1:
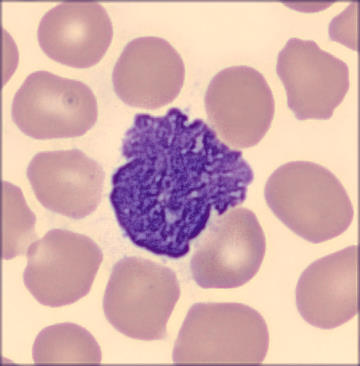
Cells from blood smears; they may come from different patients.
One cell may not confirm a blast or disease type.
Lysed cell.
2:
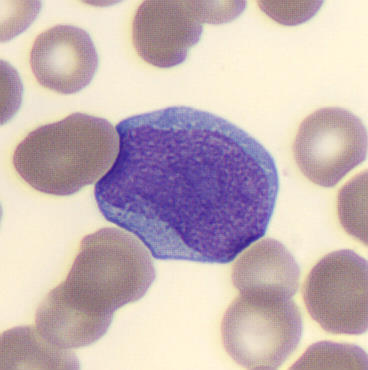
Undifferentiated blast.
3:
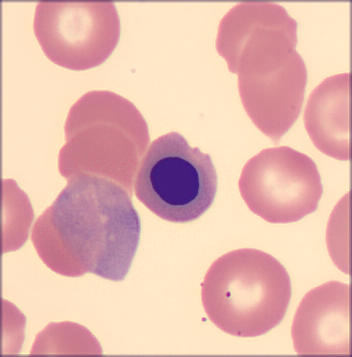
Erythroblast.
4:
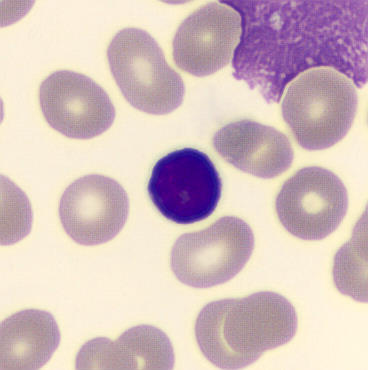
Chronic lymphocytic leukemia cell.